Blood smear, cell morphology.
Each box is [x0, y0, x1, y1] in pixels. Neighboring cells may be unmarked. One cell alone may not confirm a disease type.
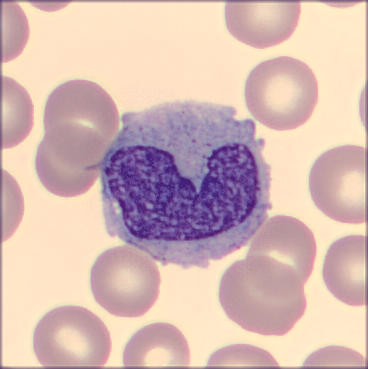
[98, 99, 273, 270]: monocyte